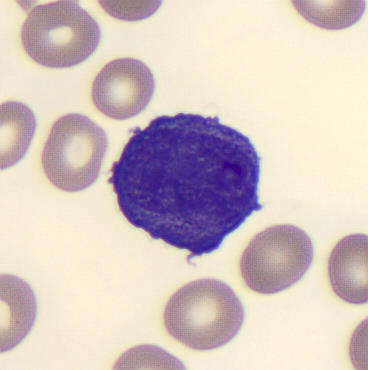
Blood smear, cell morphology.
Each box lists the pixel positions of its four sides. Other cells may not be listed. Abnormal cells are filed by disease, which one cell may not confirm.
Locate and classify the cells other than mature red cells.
Acute promyelocytic leukemia (AML-M3) cell: left=108, top=107, right=265, bottom=256